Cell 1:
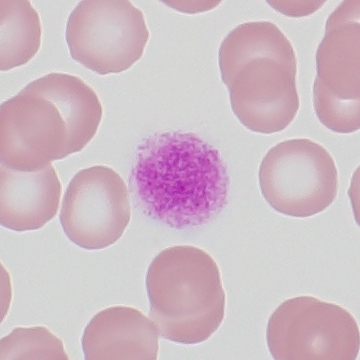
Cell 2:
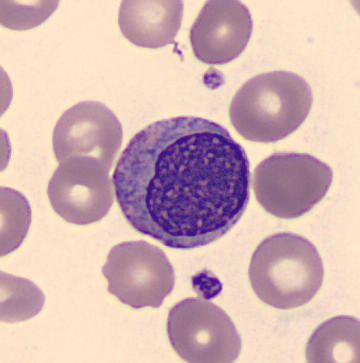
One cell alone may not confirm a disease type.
Cells from blood smears; they may come from different patients.
Cell 1: giant platelet
Cell 2: myelocyte